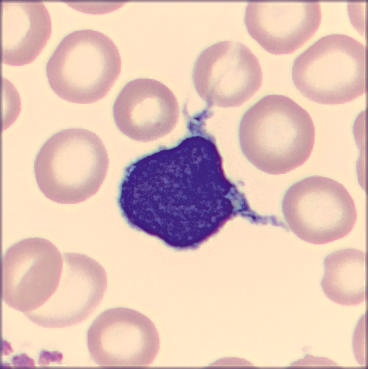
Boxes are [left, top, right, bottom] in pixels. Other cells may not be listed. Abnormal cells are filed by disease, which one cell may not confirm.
Stained blood film.
Sézary cell: [116, 120, 244, 252]